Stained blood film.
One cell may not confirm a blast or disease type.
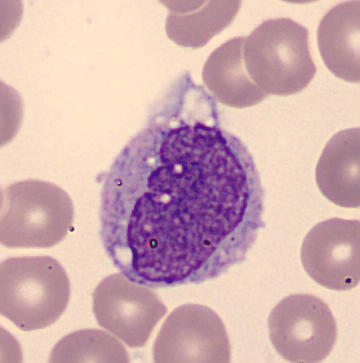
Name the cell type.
The cell is a monoblast.